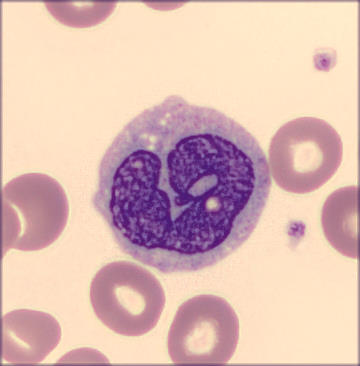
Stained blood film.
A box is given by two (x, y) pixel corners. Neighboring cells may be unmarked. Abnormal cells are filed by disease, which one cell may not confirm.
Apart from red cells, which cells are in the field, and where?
Monocyte: (92, 97)-(272, 275)